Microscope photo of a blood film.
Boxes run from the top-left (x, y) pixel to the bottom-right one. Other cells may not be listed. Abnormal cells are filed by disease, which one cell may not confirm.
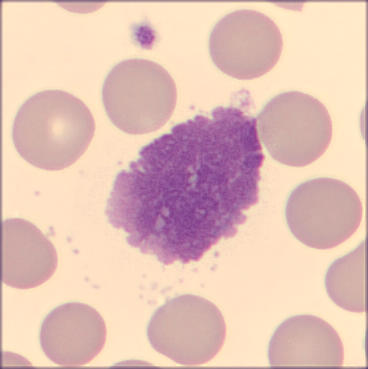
Lysed cell: (106, 108) to (263, 265)